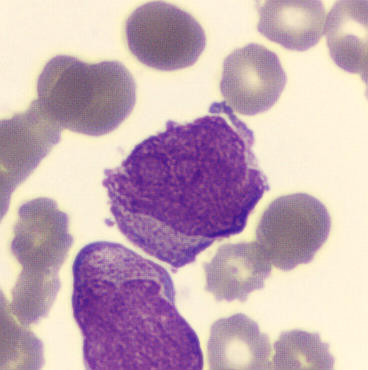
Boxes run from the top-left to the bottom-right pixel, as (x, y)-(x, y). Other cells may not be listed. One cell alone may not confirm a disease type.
Blood smear, cell morphology.
(102, 105)-(268, 270): acute promyelocytic leukemia (AML-M3) cell